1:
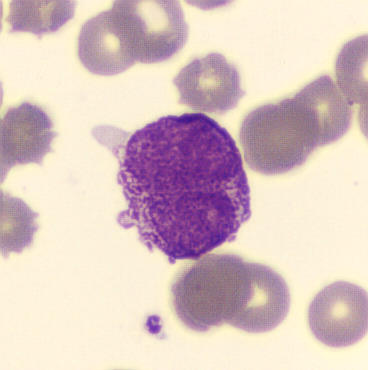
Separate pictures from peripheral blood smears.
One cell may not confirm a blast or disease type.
Acute promyelocytic leukemia (AML-M3) cell.
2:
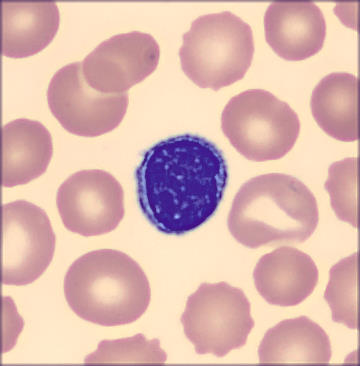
Lymphocyte.
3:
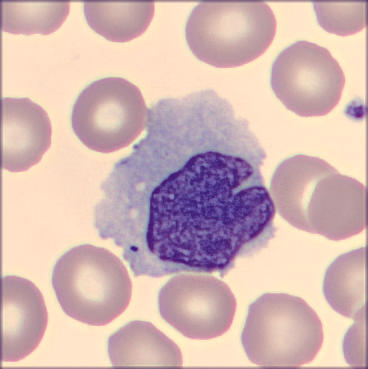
Monocyte.
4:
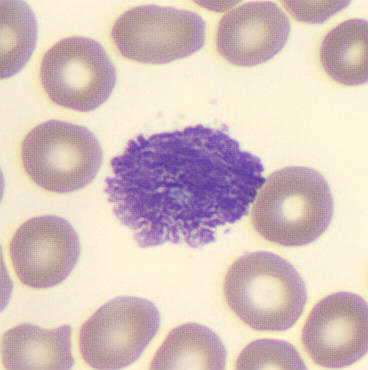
Lysed cell.
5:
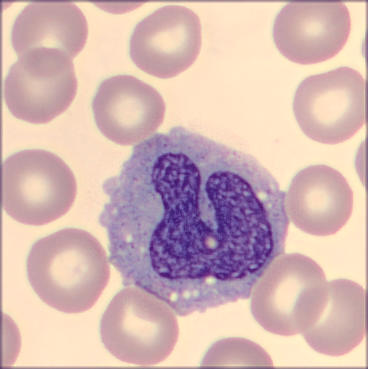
Monocyte.
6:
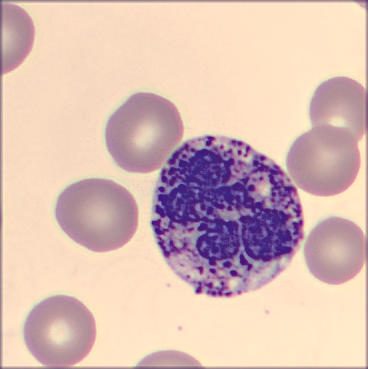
Basophil.